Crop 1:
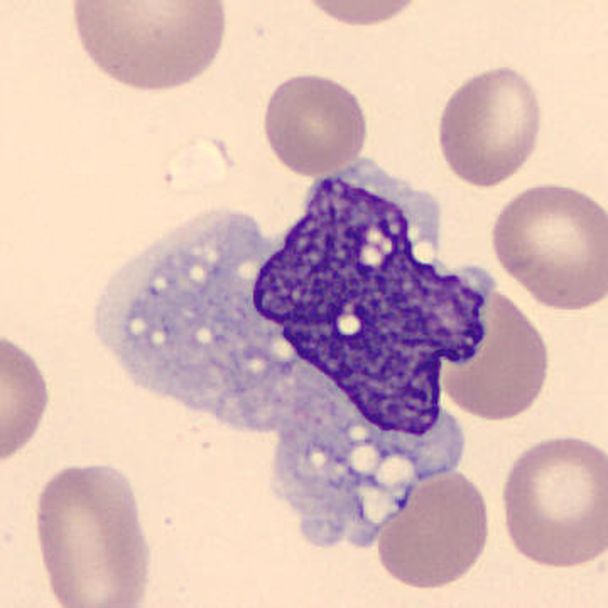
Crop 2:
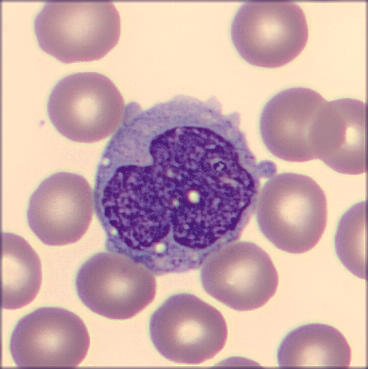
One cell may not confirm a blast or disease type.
Stained blood films; one typed cell per picture, not always from one patient.
Crop 1: monocyte
Crop 2: monocyte